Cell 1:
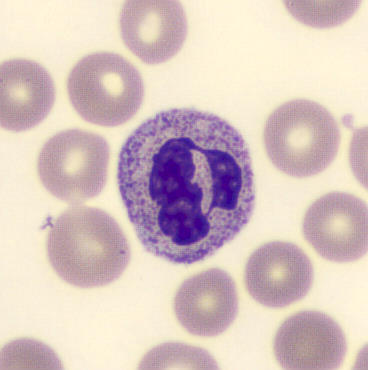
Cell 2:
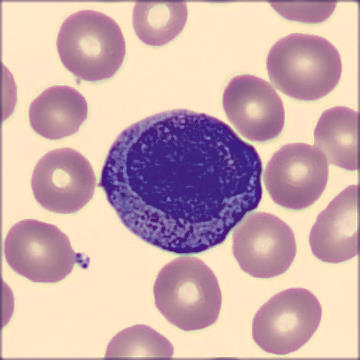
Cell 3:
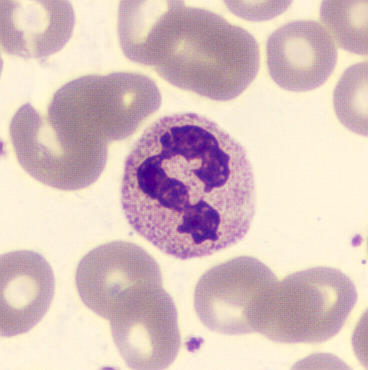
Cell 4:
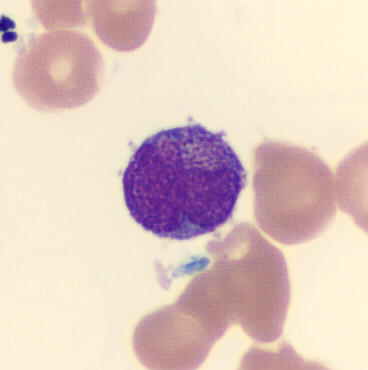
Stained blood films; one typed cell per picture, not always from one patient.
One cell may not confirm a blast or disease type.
Cell 1: neutrophil
Cell 2: acute promyelocytic leukemia (AML-M3) cell
Cell 3: neutrophil
Cell 4: acute promyelocytic leukemia (AML-M3) cell